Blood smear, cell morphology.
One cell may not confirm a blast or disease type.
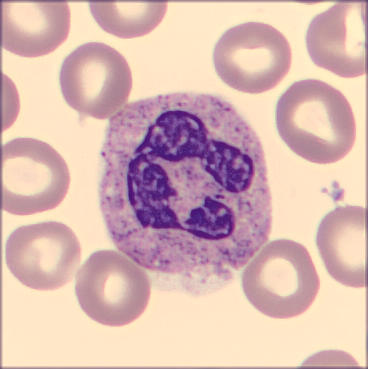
The cell is a neutrophil.